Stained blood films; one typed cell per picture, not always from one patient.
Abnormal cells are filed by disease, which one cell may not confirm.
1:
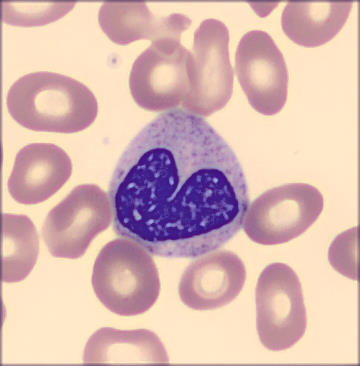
Metamyelocyte.
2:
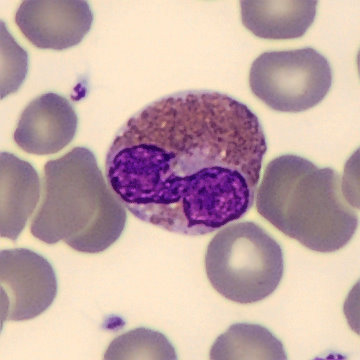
Eosinophil.